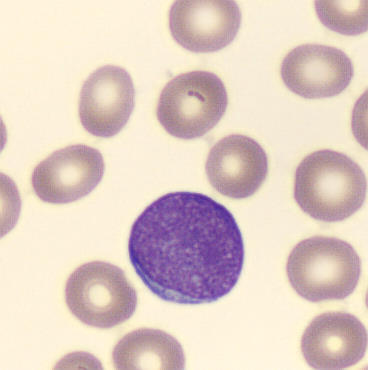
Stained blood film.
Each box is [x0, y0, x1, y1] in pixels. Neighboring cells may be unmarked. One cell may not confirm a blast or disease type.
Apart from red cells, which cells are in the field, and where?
Undifferentiated blast: [126, 188, 246, 307]